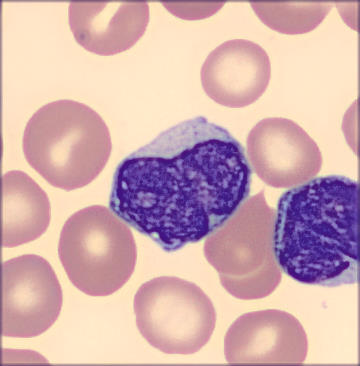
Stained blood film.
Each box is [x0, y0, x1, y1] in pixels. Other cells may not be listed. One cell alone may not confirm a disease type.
[108, 117, 252, 253]: follicular lymphoma cell